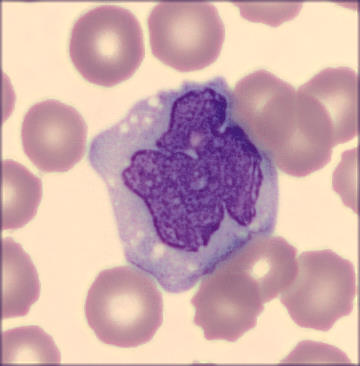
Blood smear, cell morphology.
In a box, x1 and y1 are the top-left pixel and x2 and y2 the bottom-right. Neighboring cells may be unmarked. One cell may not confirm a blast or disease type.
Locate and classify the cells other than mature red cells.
Monocyte: x1=91 y1=78 x2=278 y2=293